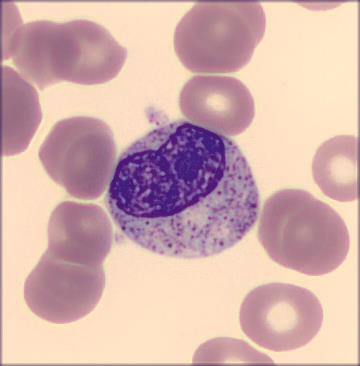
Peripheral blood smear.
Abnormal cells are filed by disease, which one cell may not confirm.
This is a metamyelocyte.